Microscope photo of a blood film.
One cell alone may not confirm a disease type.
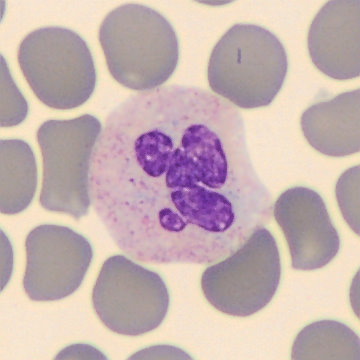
Classified as a neutrophil.